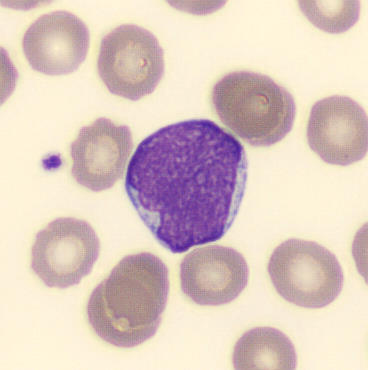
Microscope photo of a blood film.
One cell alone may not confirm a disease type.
Cell type: myeloblast.